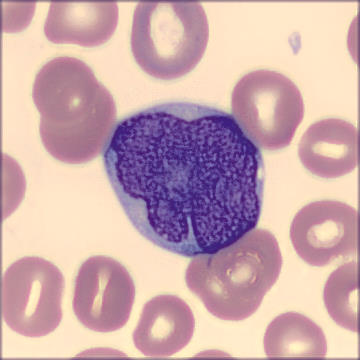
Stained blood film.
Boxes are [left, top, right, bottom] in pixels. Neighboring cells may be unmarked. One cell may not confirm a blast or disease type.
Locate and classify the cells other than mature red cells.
Myeloblast: [101, 99, 267, 258]